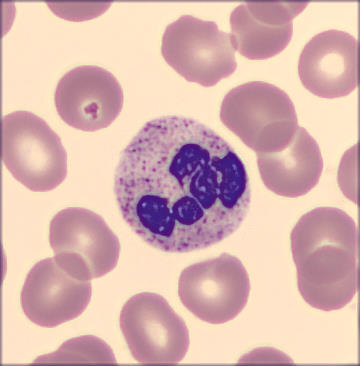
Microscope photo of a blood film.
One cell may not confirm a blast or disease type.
Neutrophil.